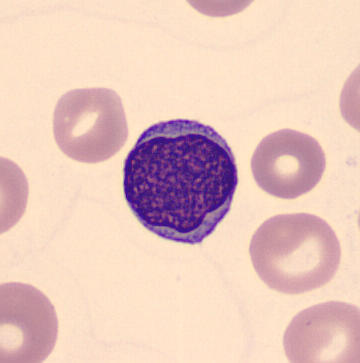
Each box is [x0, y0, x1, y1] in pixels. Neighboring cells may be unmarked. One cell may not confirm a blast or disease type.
Peripheral blood smear.
[121, 116, 239, 244]: marginal zone lymphoma cell